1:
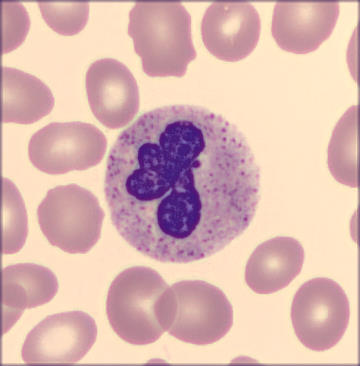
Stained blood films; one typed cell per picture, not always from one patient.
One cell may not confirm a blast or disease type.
Neutrophil.
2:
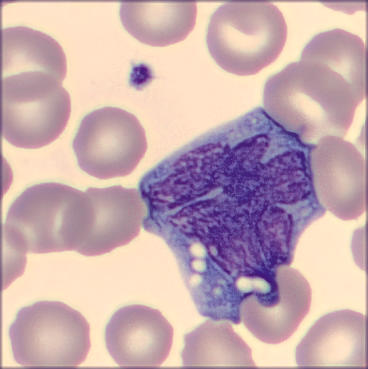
Monocyte.
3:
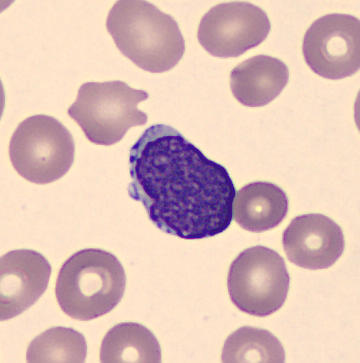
Lymphocyte.
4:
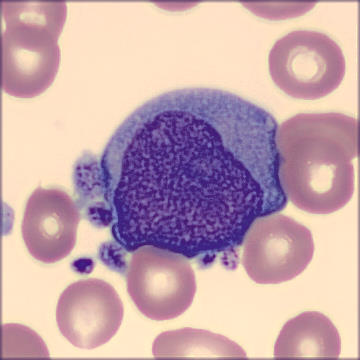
Myeloblast.
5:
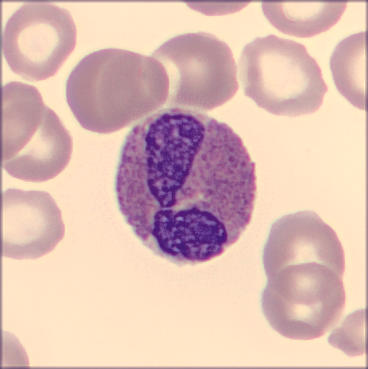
Eosinophil.
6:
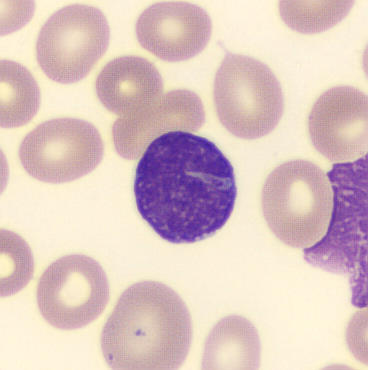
Mantle cell lymphoma cell.